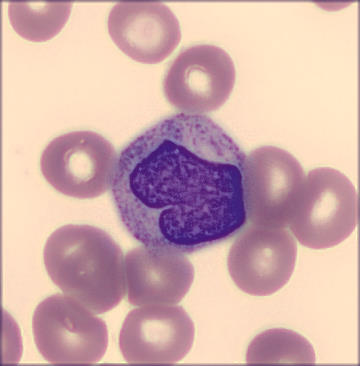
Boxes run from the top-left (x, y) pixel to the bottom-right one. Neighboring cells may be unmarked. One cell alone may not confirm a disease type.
Peripheral blood smear.
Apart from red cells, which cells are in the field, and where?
Metamyelocyte: (110, 112) to (253, 257)